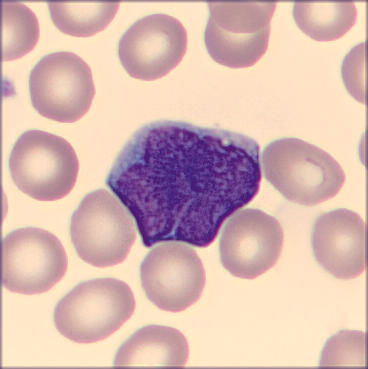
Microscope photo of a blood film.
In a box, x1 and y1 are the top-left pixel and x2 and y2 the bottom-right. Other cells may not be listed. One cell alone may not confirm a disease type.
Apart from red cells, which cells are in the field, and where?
Lymphoblast: x1=105 y1=115 x2=261 y2=250